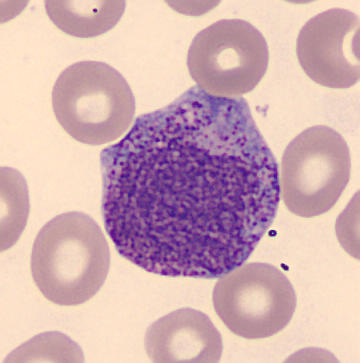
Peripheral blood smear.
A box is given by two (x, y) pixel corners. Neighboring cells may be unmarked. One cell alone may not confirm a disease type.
Promyelocyte: (99, 85)-(280, 280)